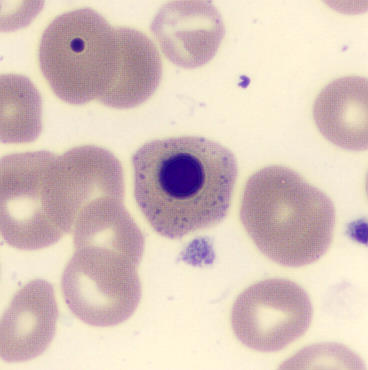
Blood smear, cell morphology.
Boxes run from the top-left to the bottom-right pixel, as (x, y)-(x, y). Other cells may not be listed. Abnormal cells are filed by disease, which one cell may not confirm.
Erythroblast: (130, 133)-(238, 239)